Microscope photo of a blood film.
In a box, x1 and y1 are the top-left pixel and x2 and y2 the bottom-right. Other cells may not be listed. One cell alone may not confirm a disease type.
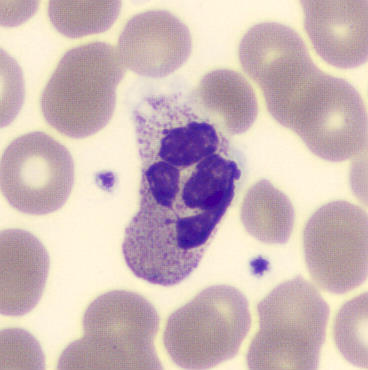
Neutrophil: x1=122 y1=89 x2=244 y2=290